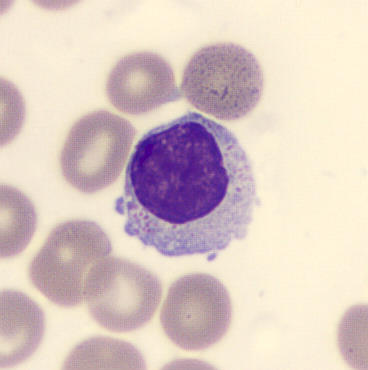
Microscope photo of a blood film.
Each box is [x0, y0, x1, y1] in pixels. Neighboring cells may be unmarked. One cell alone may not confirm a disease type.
Lymphocyte: [119, 109, 260, 261]